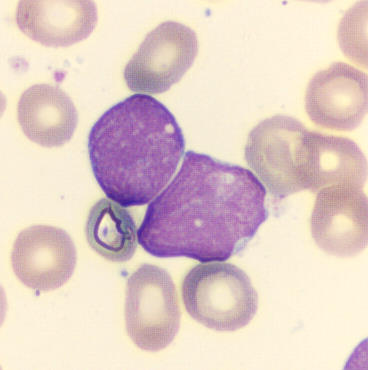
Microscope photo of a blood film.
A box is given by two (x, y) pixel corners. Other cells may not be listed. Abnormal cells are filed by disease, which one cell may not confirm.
(86, 91)-(186, 207): lymphoblast
(138, 149)-(268, 262): lymphoblast
(336, 328)-(367, 370): lymphoblast
3 cells are marked: lymphoblast (3).